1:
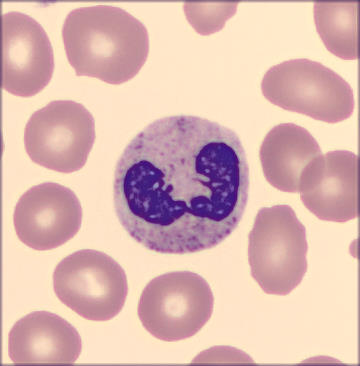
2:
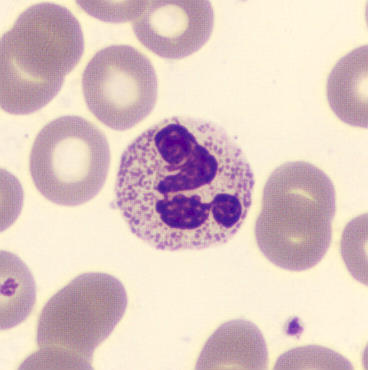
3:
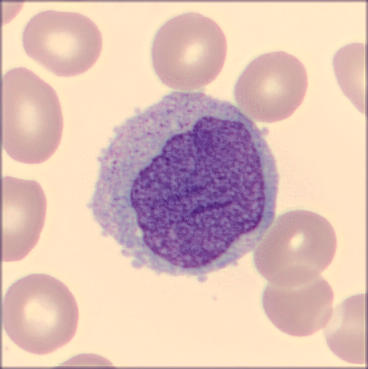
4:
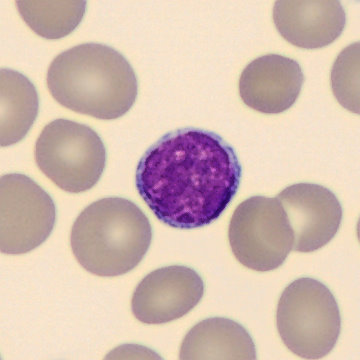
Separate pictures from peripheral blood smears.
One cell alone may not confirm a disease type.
1: neutrophil
2: neutrophil
3: monoblast
4: chronic lymphocytic leukemia cell